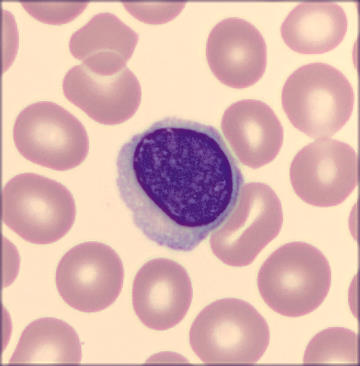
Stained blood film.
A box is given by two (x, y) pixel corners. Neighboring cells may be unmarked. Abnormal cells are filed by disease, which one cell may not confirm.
Lymphocyte: (113, 116)-(241, 251)